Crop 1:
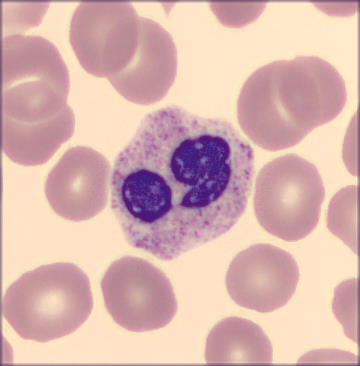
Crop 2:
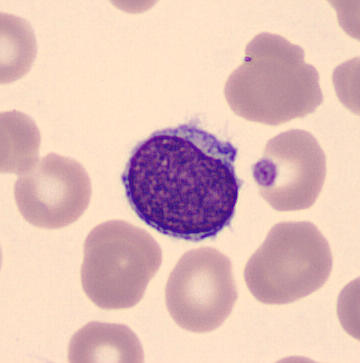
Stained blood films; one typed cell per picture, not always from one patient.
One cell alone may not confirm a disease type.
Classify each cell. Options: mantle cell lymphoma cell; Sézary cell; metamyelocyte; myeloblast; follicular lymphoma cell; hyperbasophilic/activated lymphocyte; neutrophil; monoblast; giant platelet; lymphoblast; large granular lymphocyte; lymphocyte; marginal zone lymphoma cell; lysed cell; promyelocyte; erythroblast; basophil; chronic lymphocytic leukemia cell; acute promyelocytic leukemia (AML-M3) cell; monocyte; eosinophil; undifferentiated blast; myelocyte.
Crop 1: neutrophil
Crop 2: marginal zone lymphoma cell